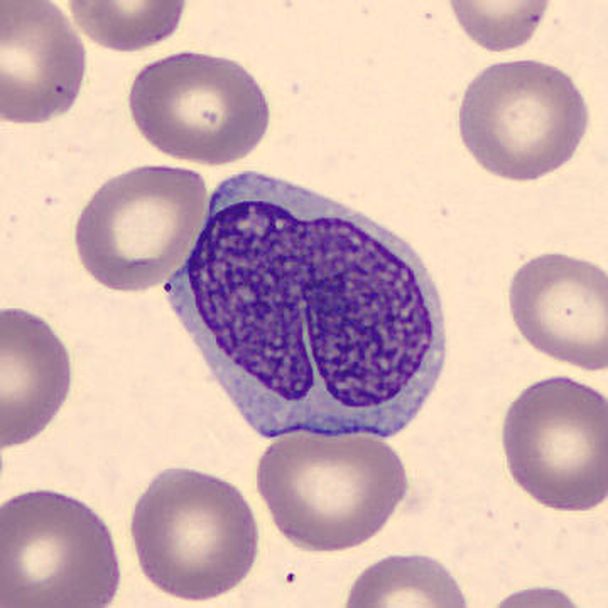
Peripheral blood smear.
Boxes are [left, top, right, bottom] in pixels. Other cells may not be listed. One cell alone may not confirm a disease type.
[164, 169, 453, 445]: monocyte